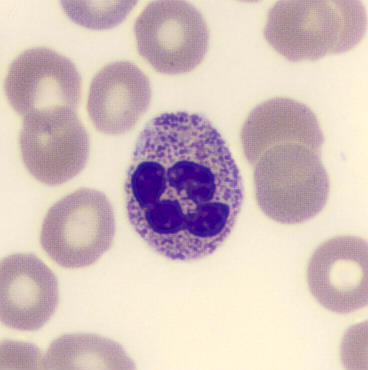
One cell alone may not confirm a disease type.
Blood smear, cell morphology.
The cell is a neutrophil.